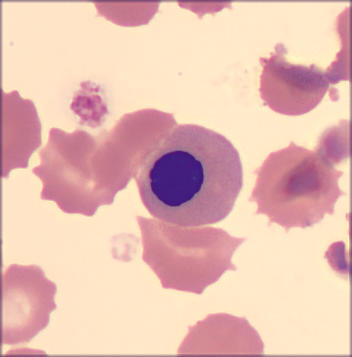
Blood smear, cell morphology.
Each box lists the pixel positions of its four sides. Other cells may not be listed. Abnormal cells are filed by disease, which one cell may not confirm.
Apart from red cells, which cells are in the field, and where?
Erythroblast: left=137, top=122, right=244, bottom=227